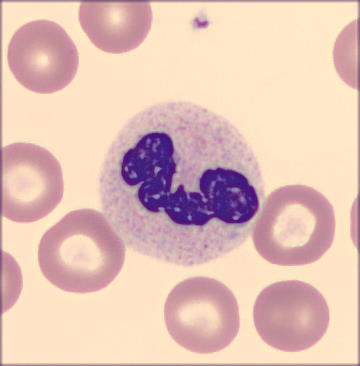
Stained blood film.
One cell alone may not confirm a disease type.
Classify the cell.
The cell is a neutrophil.